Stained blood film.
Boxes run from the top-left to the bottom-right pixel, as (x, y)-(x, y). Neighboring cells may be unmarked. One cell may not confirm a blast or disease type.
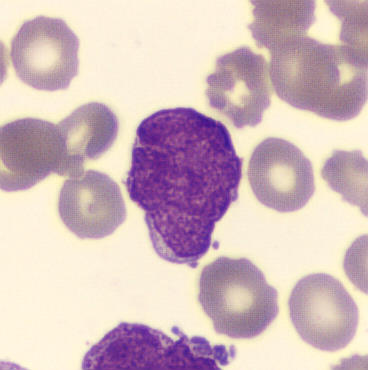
(124, 106)-(244, 267): acute promyelocytic leukemia (AML-M3) cell